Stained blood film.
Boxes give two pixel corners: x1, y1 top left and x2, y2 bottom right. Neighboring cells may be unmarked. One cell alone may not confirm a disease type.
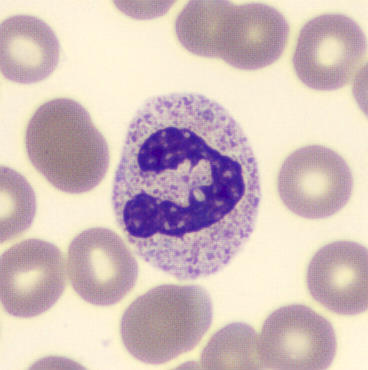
x1=111 y1=88 x2=262 y2=284: neutrophil